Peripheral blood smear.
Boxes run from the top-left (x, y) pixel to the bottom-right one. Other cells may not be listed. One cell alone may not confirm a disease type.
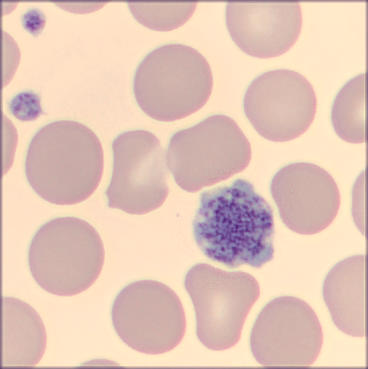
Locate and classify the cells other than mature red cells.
Giant platelet: (189, 178) to (277, 270)